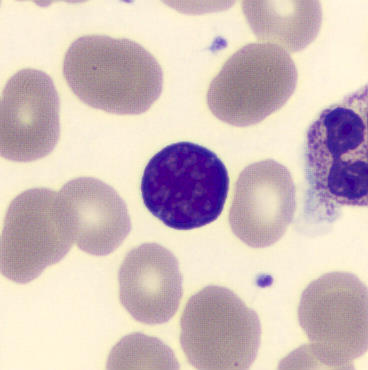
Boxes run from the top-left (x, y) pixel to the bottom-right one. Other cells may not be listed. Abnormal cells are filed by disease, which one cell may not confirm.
Stained blood film.
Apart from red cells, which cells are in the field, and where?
Chronic lymphocytic leukemia cell: (138, 138) to (231, 232)
Neutrophil: (277, 80) to (368, 200)